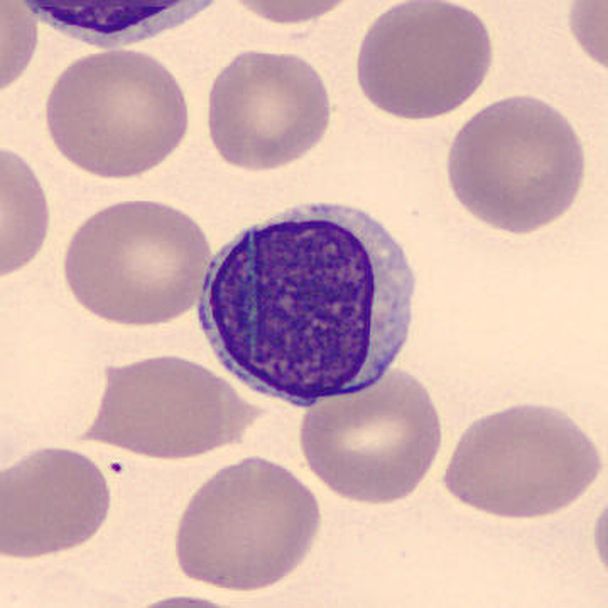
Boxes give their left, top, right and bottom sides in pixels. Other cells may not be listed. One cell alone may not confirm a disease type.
Stained blood film.
Marginal zone lymphoma cell: left=202, top=199, right=417, bottom=409